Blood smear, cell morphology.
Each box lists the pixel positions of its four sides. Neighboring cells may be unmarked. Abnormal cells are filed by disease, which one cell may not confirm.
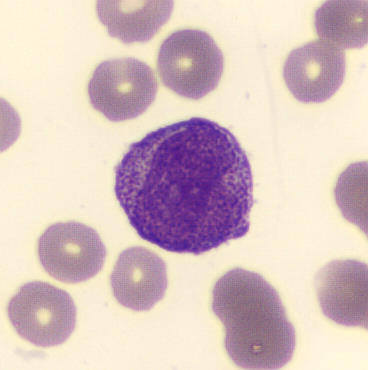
Acute promyelocytic leukemia (AML-M3) cell: left=112, top=115, right=259, bottom=258